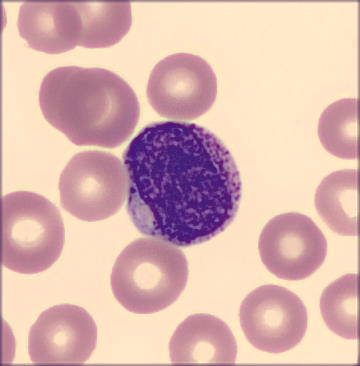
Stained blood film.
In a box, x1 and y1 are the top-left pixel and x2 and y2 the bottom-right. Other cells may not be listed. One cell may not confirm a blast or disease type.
Myelocyte: x1=121 y1=120 x2=243 y2=247